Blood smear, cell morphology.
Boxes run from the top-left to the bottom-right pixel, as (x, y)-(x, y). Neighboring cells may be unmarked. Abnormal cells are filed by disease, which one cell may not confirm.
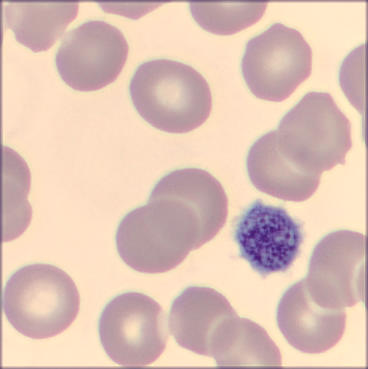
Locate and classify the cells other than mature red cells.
Giant platelet: (232, 199)-(304, 275)